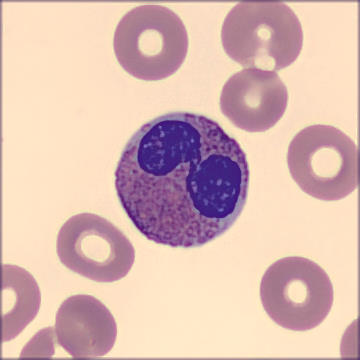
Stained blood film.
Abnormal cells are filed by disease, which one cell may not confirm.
Eosinophil.